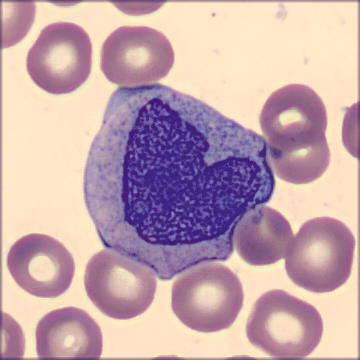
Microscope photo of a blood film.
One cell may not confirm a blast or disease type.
Acute promyelocytic leukemia (AML-M3) cell.